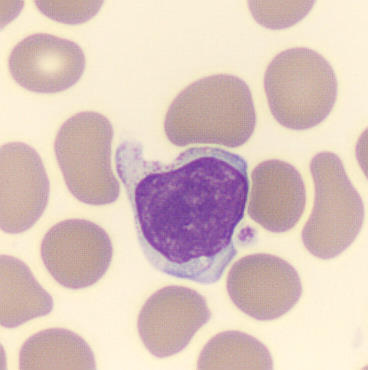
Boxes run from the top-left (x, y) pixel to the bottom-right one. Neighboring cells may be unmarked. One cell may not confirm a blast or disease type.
Microscope photo of a blood film.
Large granular lymphocyte: (126, 143) to (251, 287)